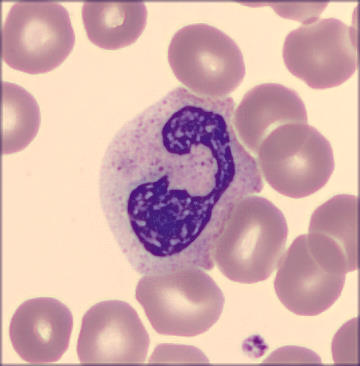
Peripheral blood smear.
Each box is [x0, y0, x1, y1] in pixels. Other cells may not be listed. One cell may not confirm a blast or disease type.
Neutrophil: [97, 83, 259, 279]